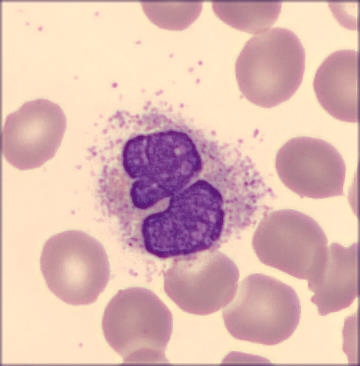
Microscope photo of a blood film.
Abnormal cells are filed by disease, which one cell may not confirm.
The cell is a lysed cell.